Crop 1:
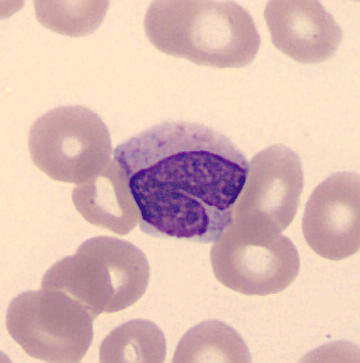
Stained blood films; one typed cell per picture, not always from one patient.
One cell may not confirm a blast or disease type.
Metamyelocyte.
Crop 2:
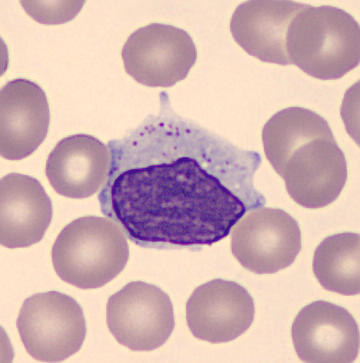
Large granular lymphocyte.